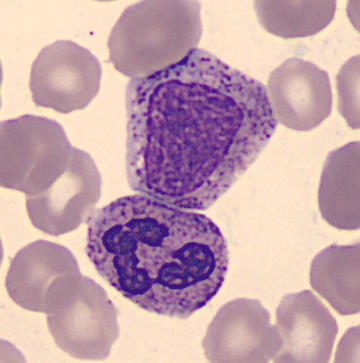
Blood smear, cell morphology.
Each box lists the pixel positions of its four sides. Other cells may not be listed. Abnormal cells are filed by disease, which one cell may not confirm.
Myelocyte: left=121, top=47, right=276, bottom=213